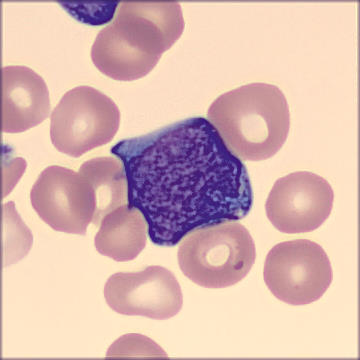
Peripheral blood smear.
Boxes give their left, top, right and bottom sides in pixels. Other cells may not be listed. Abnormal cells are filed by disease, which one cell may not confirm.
Lymphoblast: left=114, top=114, right=253, bottom=247